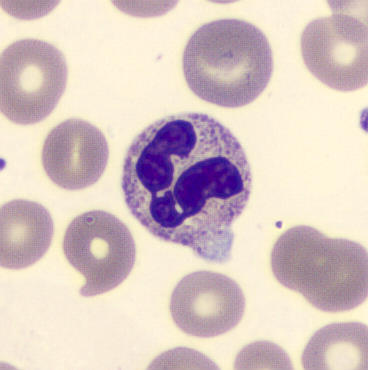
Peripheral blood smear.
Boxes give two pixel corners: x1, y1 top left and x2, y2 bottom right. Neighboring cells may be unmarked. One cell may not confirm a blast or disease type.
Neutrophil: x1=120 y1=108 x2=256 y2=263